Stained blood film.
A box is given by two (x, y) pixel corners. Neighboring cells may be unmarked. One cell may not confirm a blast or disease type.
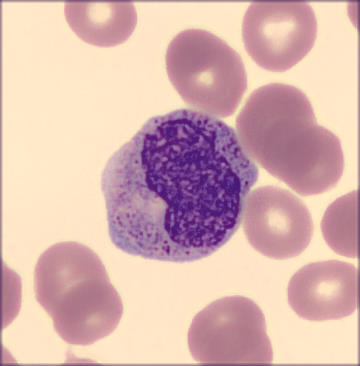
Metamyelocyte: (98, 107)-(255, 264)